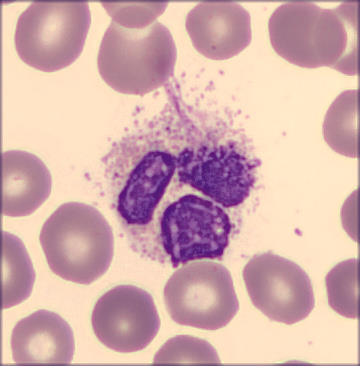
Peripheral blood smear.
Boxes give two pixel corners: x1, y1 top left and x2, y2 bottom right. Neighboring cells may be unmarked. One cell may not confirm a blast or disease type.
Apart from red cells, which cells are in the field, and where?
Lysed cell: x1=106 y1=84 x2=258 y2=265